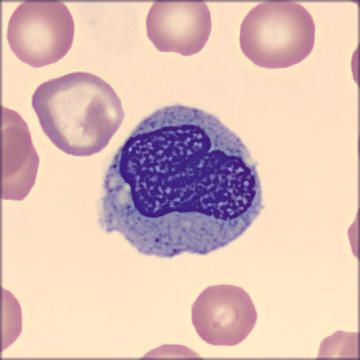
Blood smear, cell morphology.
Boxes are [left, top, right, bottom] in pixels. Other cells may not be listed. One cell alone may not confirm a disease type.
Monocyte: [98, 103, 265, 260]